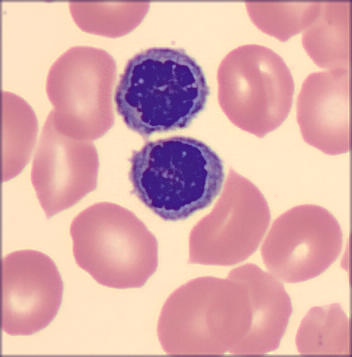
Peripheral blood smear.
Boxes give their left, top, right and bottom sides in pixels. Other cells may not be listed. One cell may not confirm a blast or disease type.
Erythroblast: left=115, top=44, right=209, bottom=136
Erythroblast: left=129, top=134, right=229, bottom=221